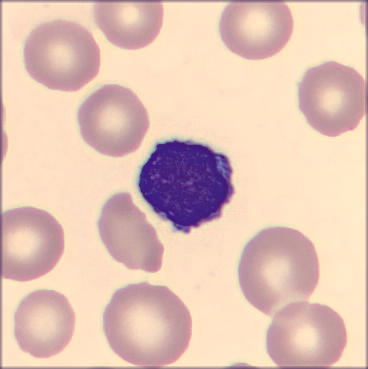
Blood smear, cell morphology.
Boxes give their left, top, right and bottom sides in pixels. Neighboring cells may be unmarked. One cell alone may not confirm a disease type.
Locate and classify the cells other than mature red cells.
Chronic lymphocytic leukemia cell: left=135, top=135, right=234, bottom=231